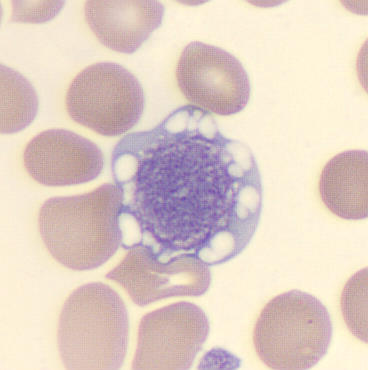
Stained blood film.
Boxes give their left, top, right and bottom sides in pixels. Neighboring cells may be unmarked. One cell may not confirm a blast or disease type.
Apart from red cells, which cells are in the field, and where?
Giant platelet: left=108, top=105, right=266, bottom=268